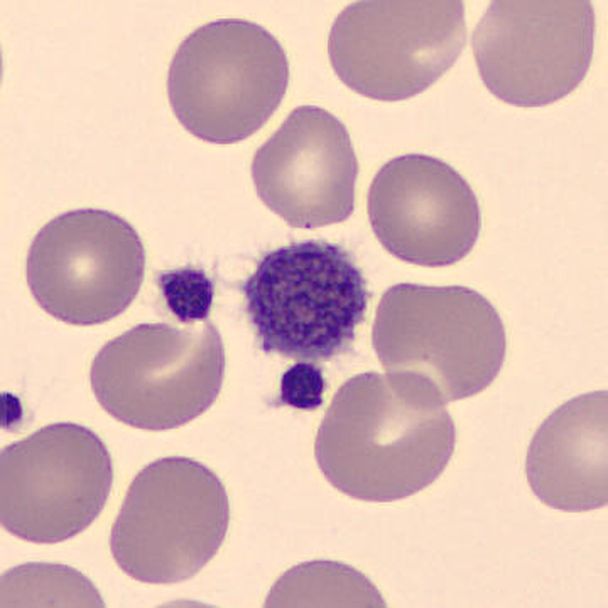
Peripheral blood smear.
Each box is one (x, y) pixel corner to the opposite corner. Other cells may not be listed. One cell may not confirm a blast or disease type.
(242, 235) to (369, 360): giant platelet